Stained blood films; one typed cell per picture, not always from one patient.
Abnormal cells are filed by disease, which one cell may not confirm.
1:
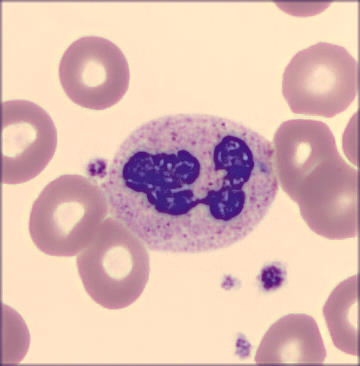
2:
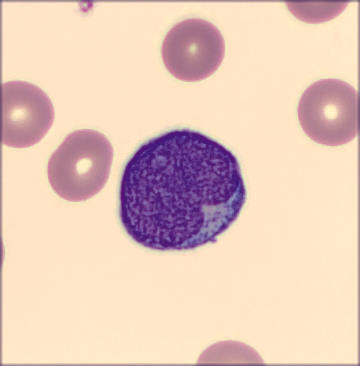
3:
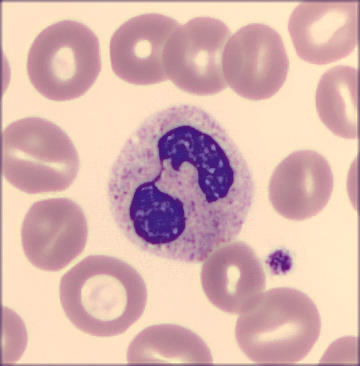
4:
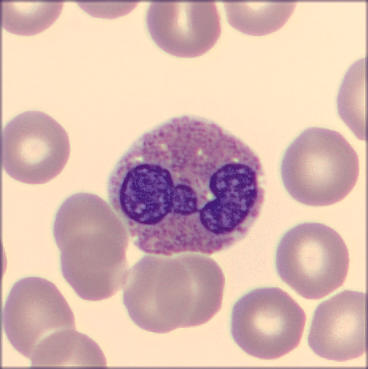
1: neutrophil
2: lymphoblast
3: neutrophil
4: eosinophil